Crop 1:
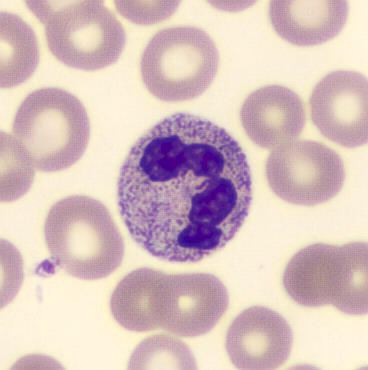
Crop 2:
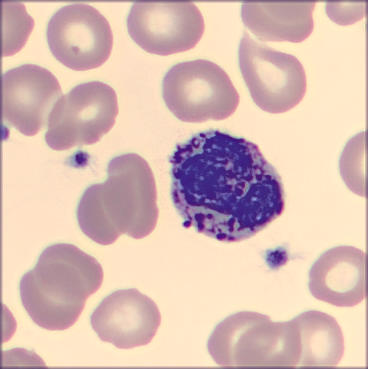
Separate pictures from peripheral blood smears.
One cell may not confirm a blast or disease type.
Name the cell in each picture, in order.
Crop 1: neutrophil
Crop 2: basophil